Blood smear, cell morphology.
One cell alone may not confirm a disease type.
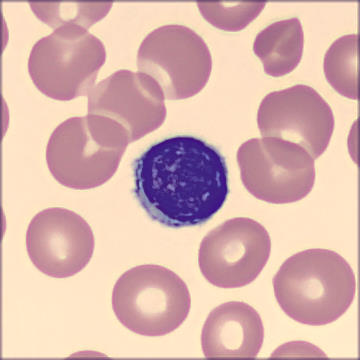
Cell type: chronic lymphocytic leukemia cell.